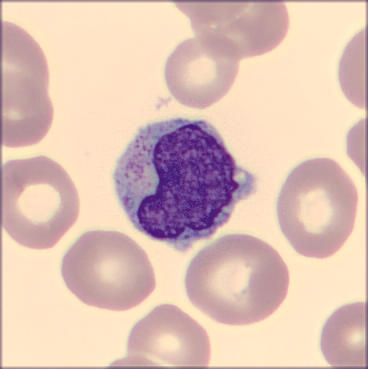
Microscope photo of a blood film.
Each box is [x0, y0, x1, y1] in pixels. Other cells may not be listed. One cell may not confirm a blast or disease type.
Large granular lymphocyte: [112, 116, 241, 252]